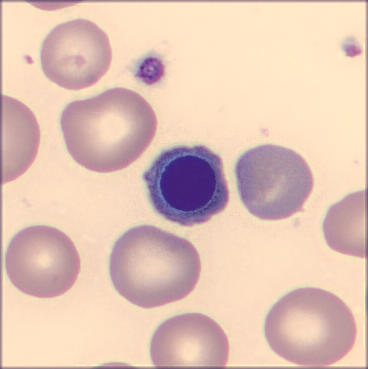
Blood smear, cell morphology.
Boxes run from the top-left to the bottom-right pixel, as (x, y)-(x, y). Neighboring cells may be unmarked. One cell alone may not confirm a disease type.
Erythroblast: (141, 141)-(231, 226)